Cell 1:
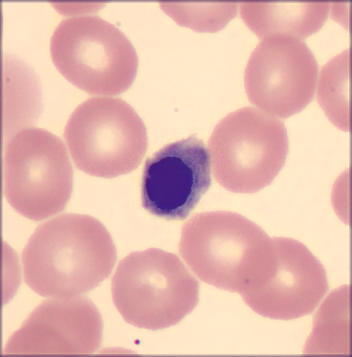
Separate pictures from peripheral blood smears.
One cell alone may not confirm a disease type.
Erythroblast.
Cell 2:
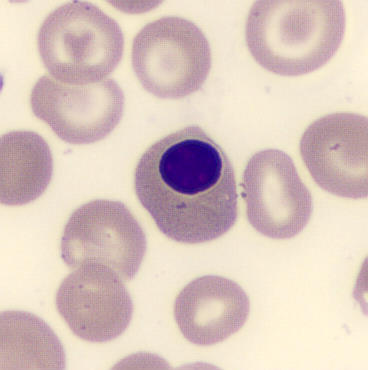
Erythroblast.
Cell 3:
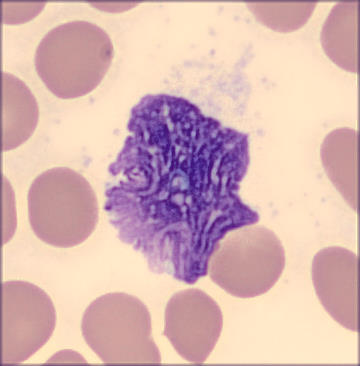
Lysed cell.